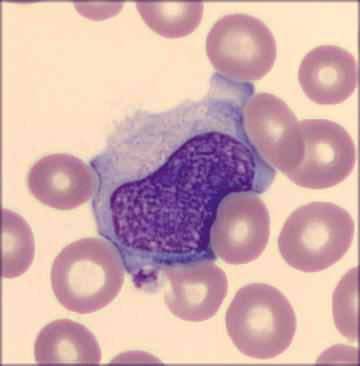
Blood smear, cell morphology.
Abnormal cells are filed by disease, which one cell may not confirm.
The cell is a hyperbasophilic/activated lymphocyte.